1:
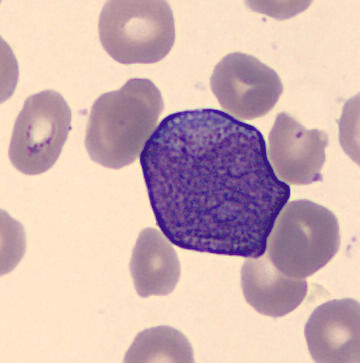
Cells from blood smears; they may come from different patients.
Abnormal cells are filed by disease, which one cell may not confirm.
Acute promyelocytic leukemia (AML-M3) cell.
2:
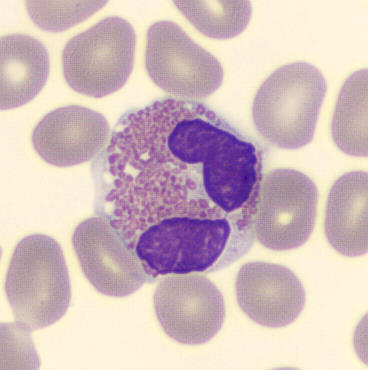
Eosinophil.